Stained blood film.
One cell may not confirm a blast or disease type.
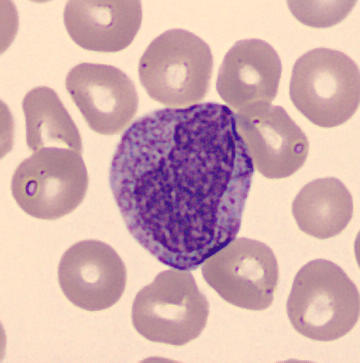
Classified as a myelocyte.